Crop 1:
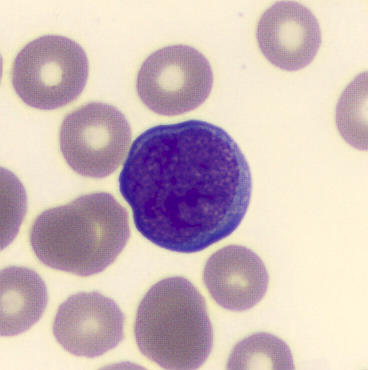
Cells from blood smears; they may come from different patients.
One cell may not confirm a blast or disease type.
Undifferentiated blast.
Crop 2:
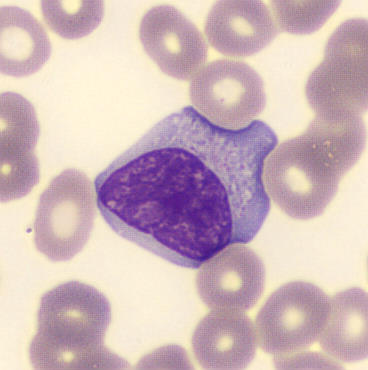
Hyperbasophilic/activated lymphocyte.
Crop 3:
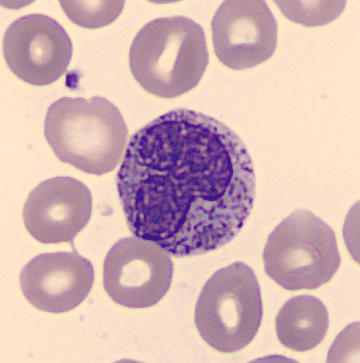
Metamyelocyte.
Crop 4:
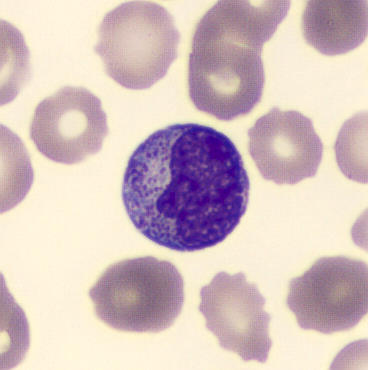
Metamyelocyte.
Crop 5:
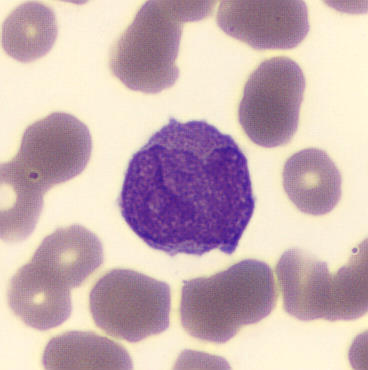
Acute promyelocytic leukemia (AML-M3) cell.
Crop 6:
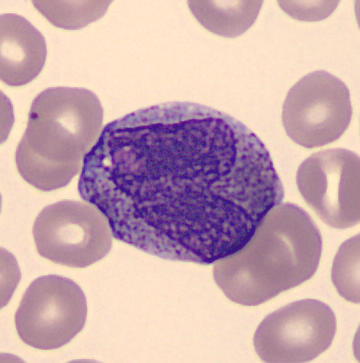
Promyelocyte.